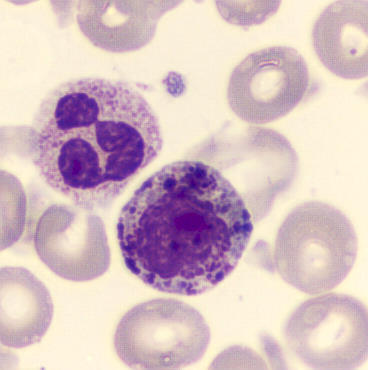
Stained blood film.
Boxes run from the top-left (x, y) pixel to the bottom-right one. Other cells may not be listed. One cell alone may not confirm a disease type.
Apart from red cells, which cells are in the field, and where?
Neutrophil: (27, 72) to (150, 191)
Basophil: (113, 160) to (253, 297)